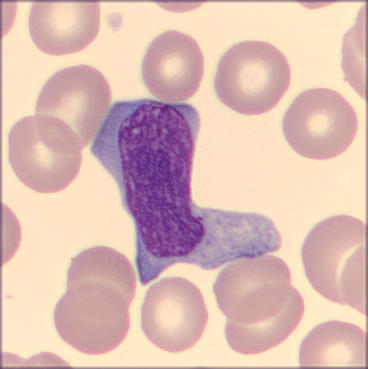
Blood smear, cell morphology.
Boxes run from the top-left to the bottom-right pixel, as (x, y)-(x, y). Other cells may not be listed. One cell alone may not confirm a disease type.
Hyperbasophilic/activated lymphocyte: (93, 96)-(204, 283)